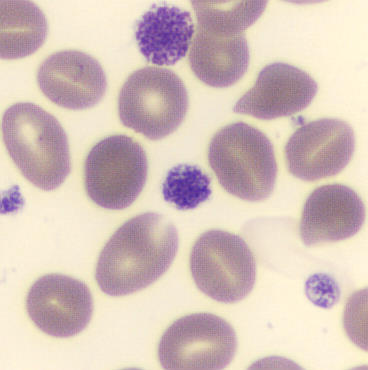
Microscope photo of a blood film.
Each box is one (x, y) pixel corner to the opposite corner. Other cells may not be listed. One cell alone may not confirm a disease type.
Giant platelet: (129, 5) to (190, 70)
Giant platelet: (158, 149) to (221, 214)